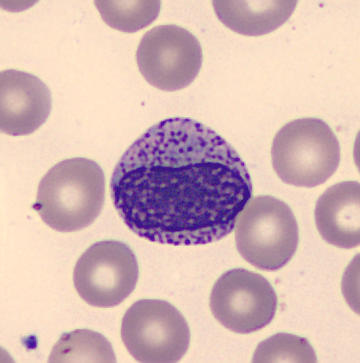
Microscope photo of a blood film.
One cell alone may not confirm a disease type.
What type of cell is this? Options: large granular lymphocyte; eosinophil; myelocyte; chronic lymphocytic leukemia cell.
The cell is a myelocyte.